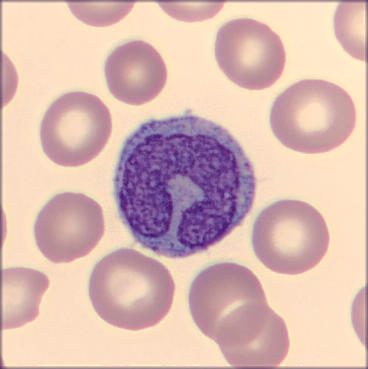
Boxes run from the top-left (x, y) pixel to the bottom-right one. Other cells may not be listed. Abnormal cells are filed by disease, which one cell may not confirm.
Microscope photo of a blood film.
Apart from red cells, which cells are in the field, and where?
Monocyte: (111, 112) to (257, 260)